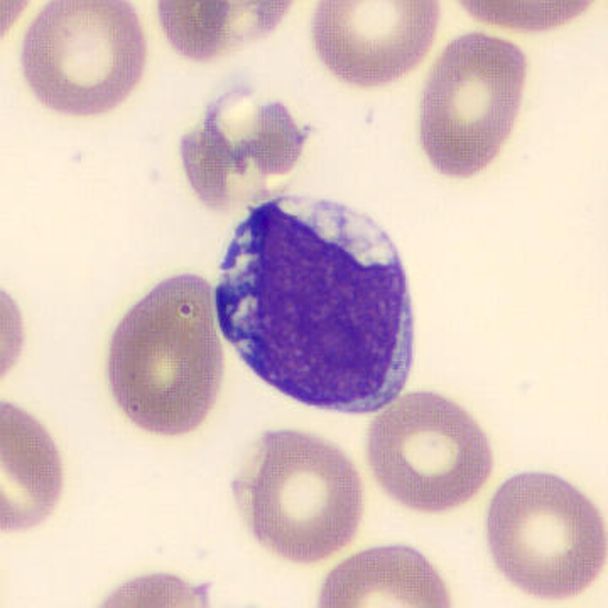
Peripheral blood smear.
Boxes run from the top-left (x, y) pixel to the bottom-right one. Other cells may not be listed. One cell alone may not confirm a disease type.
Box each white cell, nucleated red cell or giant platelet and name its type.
Undifferentiated blast: (212, 189) to (421, 417)